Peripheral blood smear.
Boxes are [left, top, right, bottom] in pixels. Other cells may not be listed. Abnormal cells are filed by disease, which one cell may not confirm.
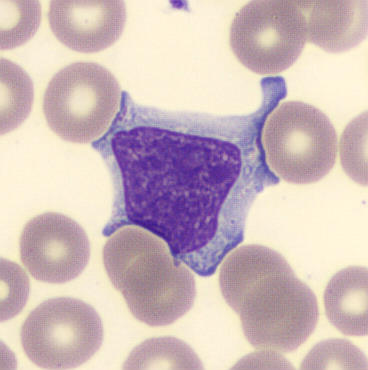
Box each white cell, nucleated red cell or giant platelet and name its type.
Hyperbasophilic/activated lymphocyte: [96, 103, 267, 276]